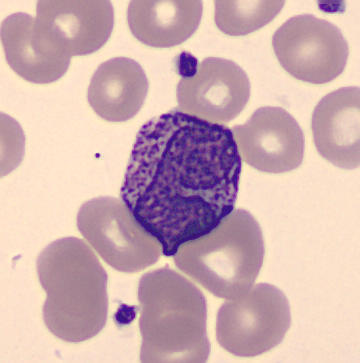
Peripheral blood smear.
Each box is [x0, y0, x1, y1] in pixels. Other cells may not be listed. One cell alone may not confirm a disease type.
Metamyelocyte: [120, 106, 243, 254]